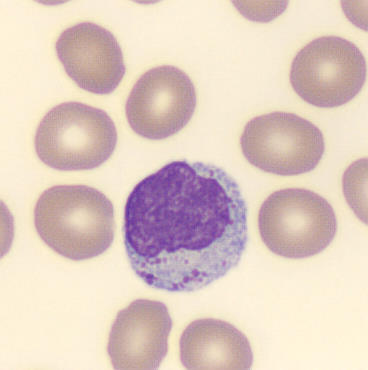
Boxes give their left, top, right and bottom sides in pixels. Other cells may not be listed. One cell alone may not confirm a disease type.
Blood smear, cell morphology.
Large granular lymphocyte: left=119, top=156, right=253, bottom=296